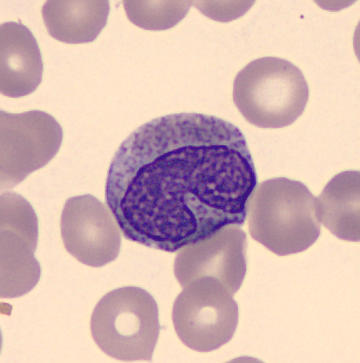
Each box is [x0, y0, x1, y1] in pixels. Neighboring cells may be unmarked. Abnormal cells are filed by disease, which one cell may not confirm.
Microscope photo of a blood film.
Metamyelocyte: [103, 111, 258, 254]